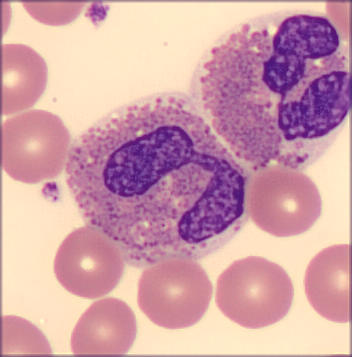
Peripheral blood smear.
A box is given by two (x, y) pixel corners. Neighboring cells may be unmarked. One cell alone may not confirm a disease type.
Eosinophil: (67, 91)-(246, 268)
Eosinophil: (195, 8)-(351, 171)